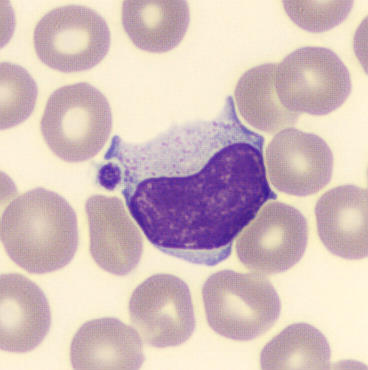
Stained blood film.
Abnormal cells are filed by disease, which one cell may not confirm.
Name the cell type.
Hyperbasophilic/activated lymphocyte.